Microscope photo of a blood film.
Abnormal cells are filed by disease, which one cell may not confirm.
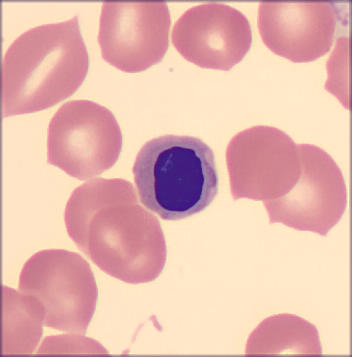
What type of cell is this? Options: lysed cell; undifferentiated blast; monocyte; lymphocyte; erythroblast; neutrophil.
Erythroblast.